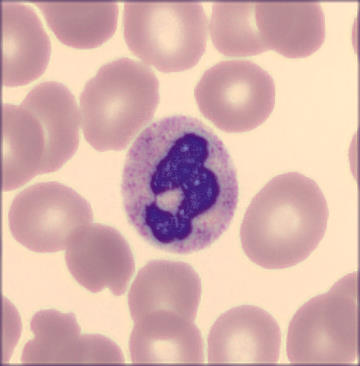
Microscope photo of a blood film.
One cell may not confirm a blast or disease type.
This is a neutrophil.